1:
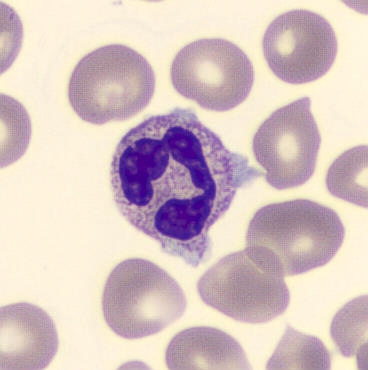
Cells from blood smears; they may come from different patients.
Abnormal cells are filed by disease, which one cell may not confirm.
Neutrophil.
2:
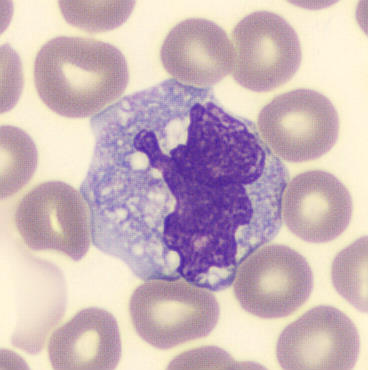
Monocyte.
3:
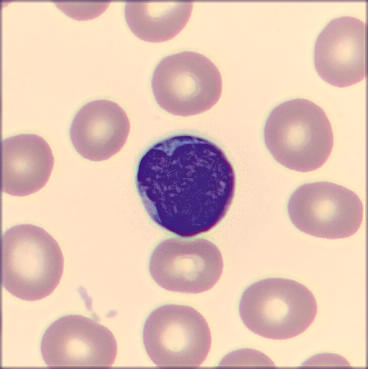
Chronic lymphocytic leukemia cell.
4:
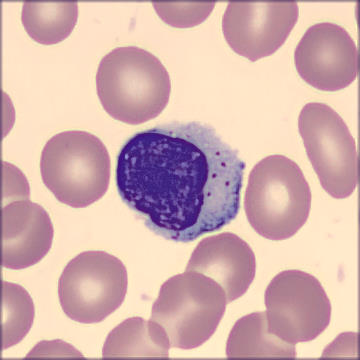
Large granular lymphocyte.
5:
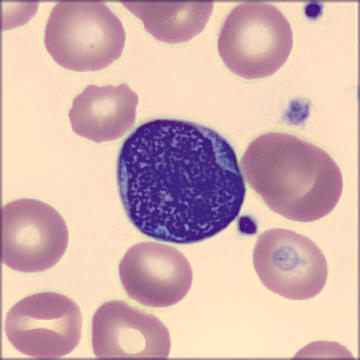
Myeloblast.
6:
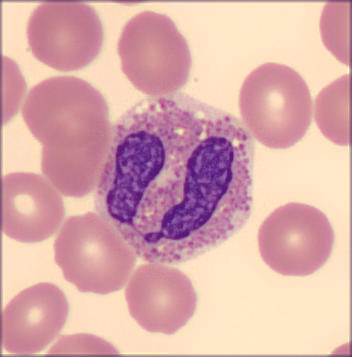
Eosinophil.
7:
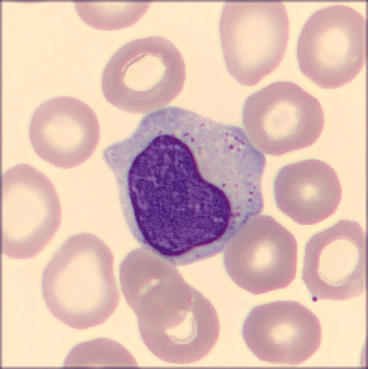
Large granular lymphocyte.
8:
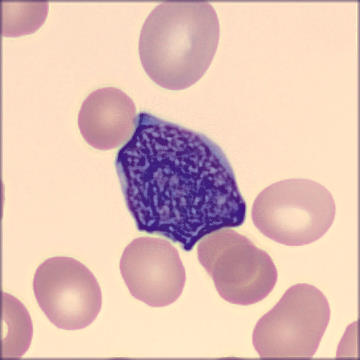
Lymphoblast.